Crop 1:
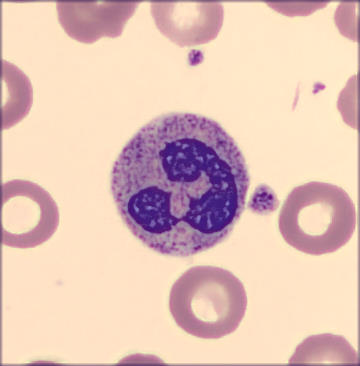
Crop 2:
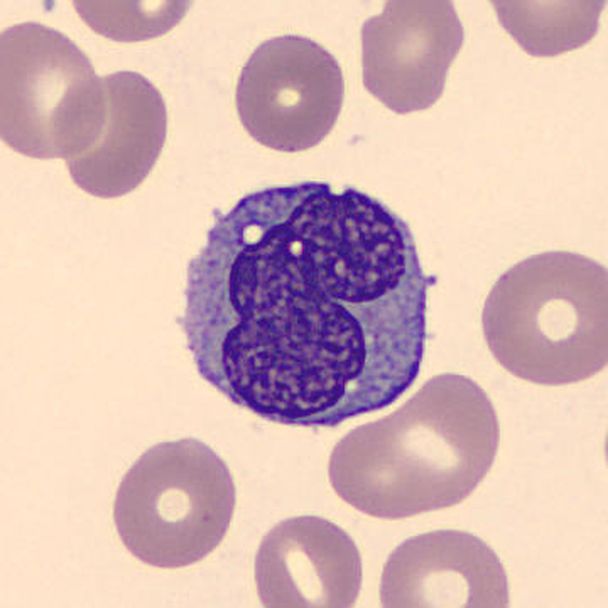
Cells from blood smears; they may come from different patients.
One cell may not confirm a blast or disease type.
Crop 1: neutrophil
Crop 2: monocyte